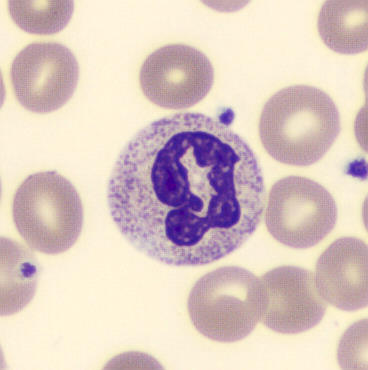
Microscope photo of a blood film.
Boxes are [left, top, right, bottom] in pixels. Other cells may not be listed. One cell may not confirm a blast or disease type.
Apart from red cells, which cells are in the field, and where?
Neutrophil: [105, 107, 266, 269]